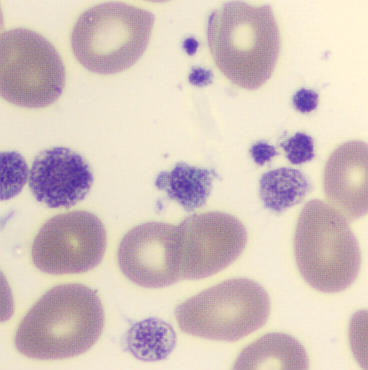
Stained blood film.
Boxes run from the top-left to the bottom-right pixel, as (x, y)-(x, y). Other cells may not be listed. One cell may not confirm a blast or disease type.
Giant platelet: (28, 145)-(92, 208)
Giant platelet: (255, 165)-(314, 212)